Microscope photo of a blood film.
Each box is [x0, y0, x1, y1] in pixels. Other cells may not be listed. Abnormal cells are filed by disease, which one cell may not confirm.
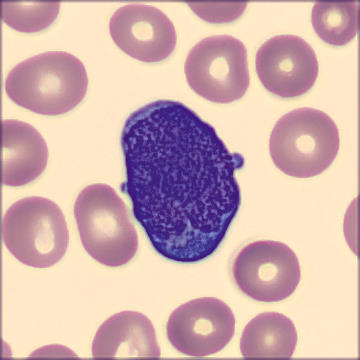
[118, 100, 244, 263]: acute promyelocytic leukemia (AML-M3) cell